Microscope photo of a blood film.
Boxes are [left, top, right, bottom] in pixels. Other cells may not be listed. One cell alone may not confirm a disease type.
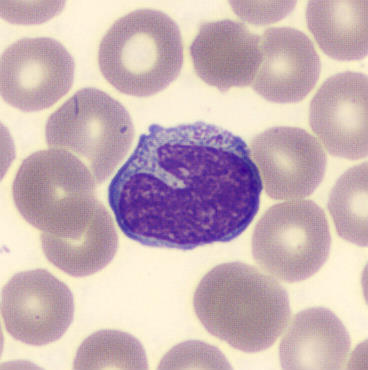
Hyperbasophilic/activated lymphocyte: [102, 117, 259, 250]